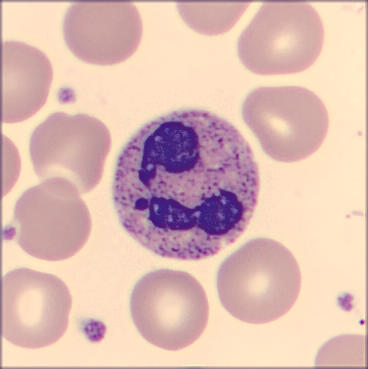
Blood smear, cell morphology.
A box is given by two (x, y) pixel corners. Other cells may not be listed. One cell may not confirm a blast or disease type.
Neutrophil: (110, 105)-(260, 260)